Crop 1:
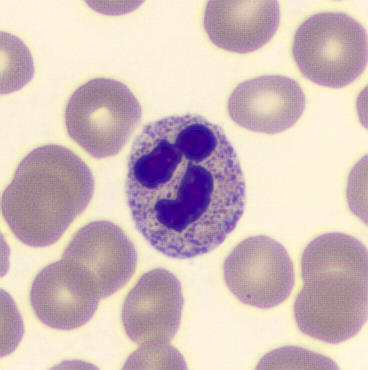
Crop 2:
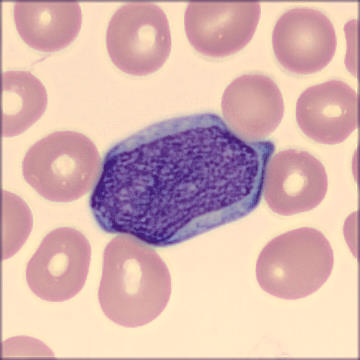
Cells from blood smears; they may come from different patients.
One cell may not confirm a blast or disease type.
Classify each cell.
Crop 1: neutrophil
Crop 2: undifferentiated blast